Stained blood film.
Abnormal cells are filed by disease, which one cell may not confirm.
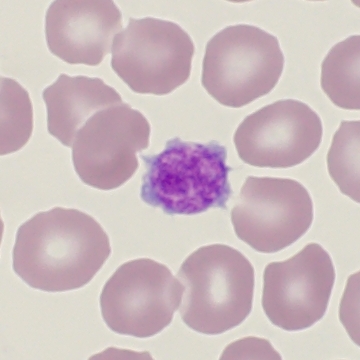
Giant platelet.